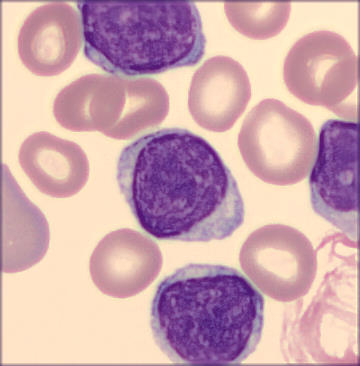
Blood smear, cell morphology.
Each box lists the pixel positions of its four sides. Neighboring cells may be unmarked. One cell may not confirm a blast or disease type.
3 cells are marked: chronic lymphocytic leukemia cell (3).
Chronic lymphocytic leukemia cell: left=97, top=1, right=211, bottom=82
Chronic lymphocytic leukemia cell: left=116, top=126, right=244, bottom=243
Chronic lymphocytic leukemia cell: left=149, top=261, right=264, bottom=365